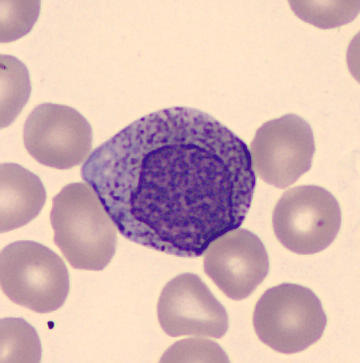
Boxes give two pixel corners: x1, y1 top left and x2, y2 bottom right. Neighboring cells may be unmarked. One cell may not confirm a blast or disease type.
Microscope photo of a blood film.
x1=83 y1=103 x2=256 y2=258: promyelocyte